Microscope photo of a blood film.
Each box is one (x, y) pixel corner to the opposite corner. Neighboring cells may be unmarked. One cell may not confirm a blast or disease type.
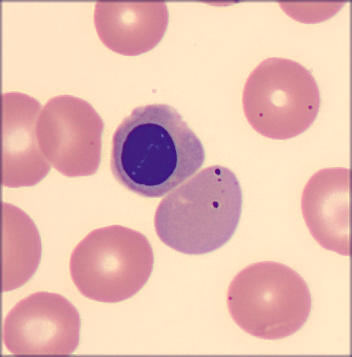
Erythroblast: (109, 101) to (204, 198)